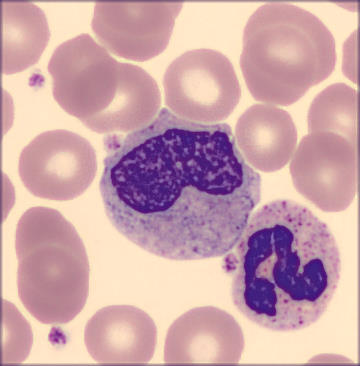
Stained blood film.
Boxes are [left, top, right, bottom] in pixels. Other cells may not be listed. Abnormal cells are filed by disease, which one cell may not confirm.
[98, 109, 260, 262]: metamyelocyte